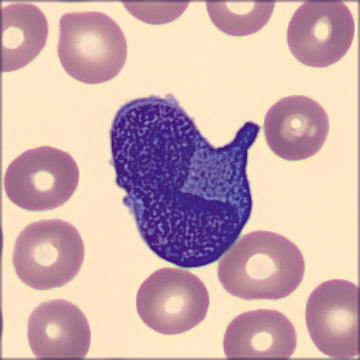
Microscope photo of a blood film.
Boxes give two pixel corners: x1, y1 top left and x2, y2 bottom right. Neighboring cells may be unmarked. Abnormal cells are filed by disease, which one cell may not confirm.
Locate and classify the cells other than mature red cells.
Acute promyelocytic leukemia (AML-M3) cell: x1=108 y1=94 x2=257 y2=270